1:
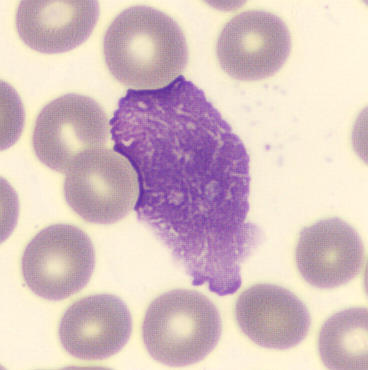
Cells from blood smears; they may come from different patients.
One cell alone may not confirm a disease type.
Lysed cell.
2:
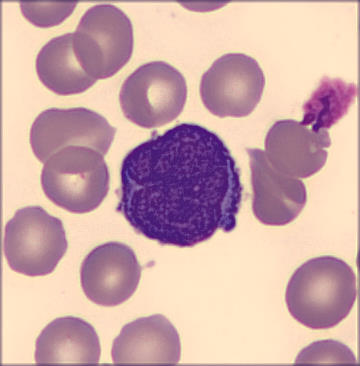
Acute promyelocytic leukemia (AML-M3) cell.